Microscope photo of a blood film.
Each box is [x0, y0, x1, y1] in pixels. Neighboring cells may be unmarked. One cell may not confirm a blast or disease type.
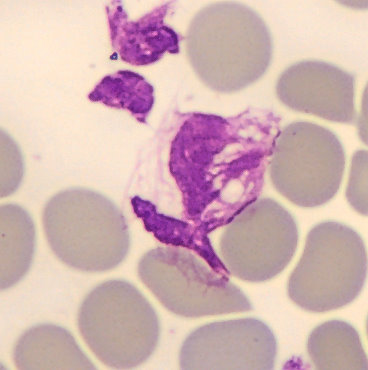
[122, 105, 278, 250]: lysed cell